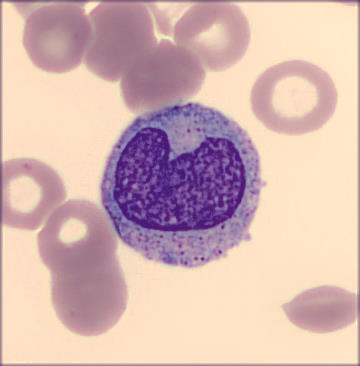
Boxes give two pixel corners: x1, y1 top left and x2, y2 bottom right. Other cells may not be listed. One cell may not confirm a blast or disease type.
Peripheral blood smear.
Monocyte: x1=98 y1=100 x2=265 y2=270